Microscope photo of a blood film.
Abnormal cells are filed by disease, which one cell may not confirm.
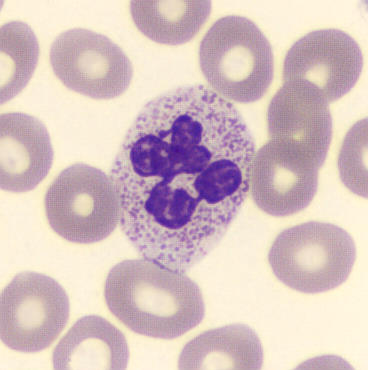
Neutrophil.